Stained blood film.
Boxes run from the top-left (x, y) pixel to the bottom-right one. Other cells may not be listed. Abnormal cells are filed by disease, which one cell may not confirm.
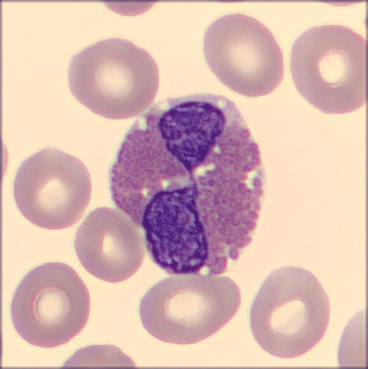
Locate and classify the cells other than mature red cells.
Eosinophil: (107, 93) to (265, 278)